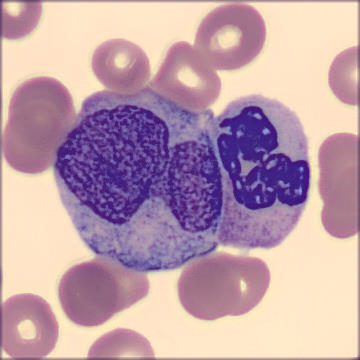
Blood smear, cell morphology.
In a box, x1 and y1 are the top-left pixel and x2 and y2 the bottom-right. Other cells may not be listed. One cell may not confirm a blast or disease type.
Acute promyelocytic leukemia (AML-M3) cell: x1=53 y1=85 x2=222 y2=275